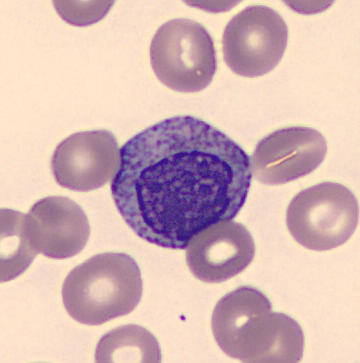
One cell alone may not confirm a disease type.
Blood smear, cell morphology.
Myelocyte.